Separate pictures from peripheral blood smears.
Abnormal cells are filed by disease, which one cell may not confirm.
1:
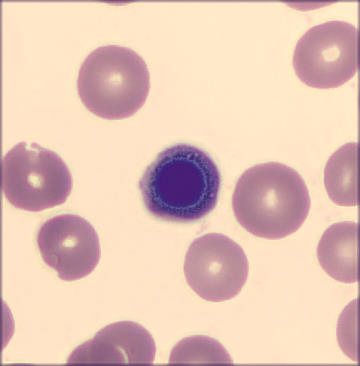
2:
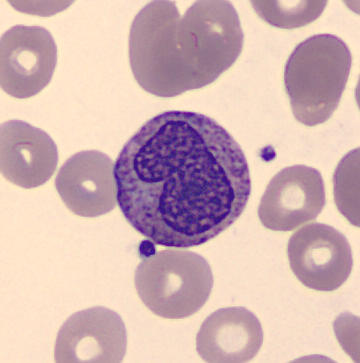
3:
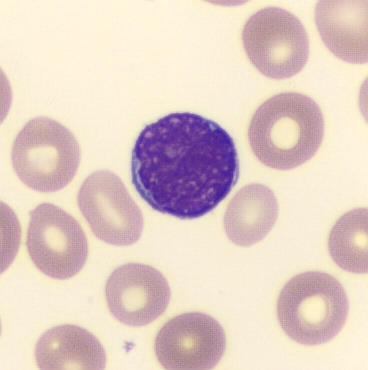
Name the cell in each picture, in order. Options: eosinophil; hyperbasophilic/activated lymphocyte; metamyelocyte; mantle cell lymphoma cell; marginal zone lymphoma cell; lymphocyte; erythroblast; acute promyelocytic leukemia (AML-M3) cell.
1: erythroblast
2: metamyelocyte
3: mantle cell lymphoma cell